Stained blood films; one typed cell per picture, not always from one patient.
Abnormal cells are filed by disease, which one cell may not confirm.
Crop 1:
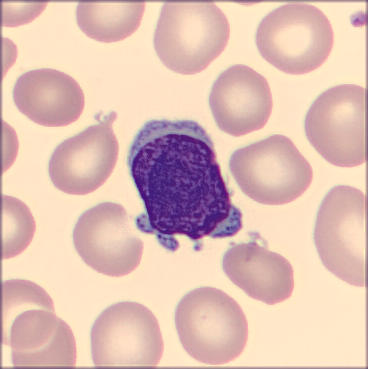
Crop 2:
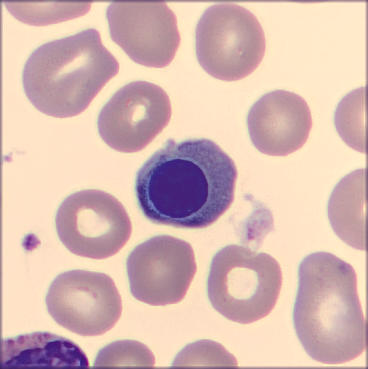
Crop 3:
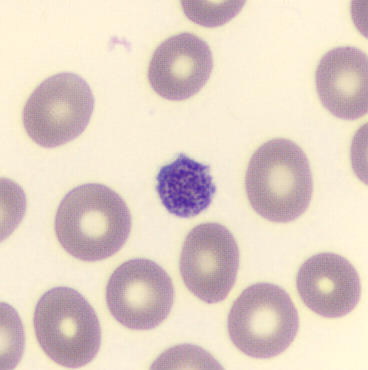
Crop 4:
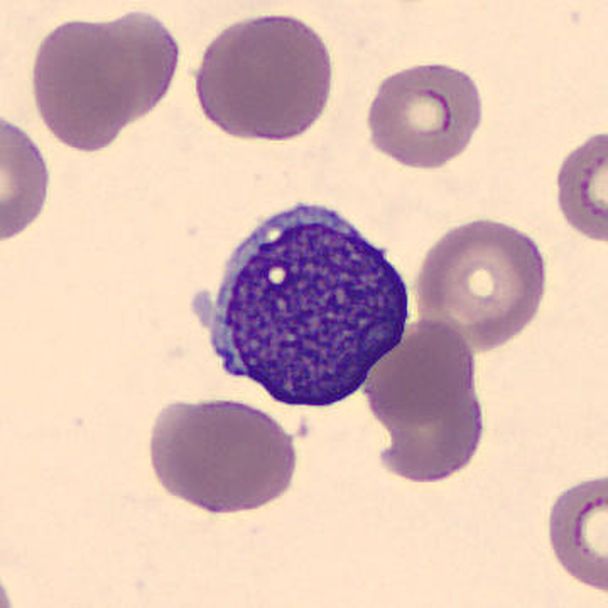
Crop 1: Sézary cell
Crop 2: erythroblast
Crop 3: giant platelet
Crop 4: undifferentiated blast